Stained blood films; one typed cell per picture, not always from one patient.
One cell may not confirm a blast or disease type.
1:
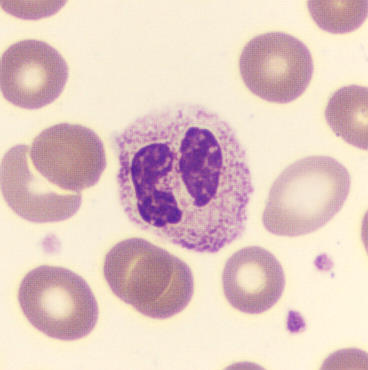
Neutrophil.
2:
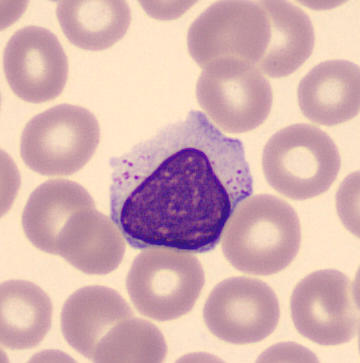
Large granular lymphocyte.
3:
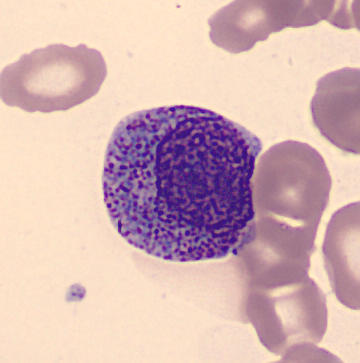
Promyelocyte.
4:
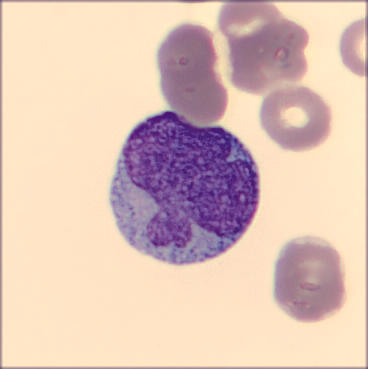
Monocyte.
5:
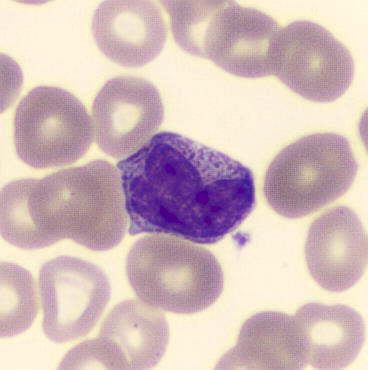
Metamyelocyte.
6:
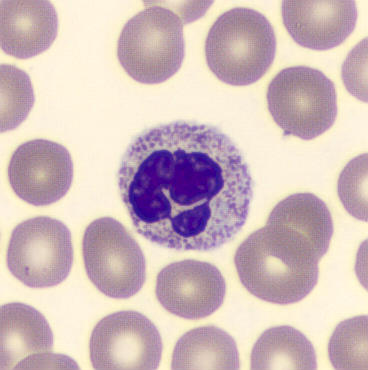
Neutrophil.